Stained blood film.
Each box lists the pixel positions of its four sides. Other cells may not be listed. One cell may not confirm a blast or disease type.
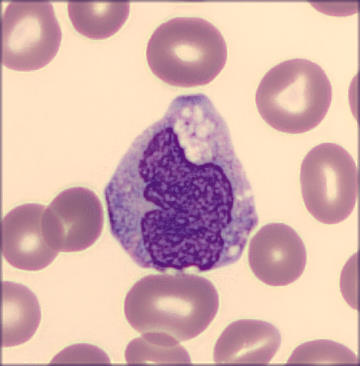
Monocyte: left=102, top=94, right=258, bottom=277